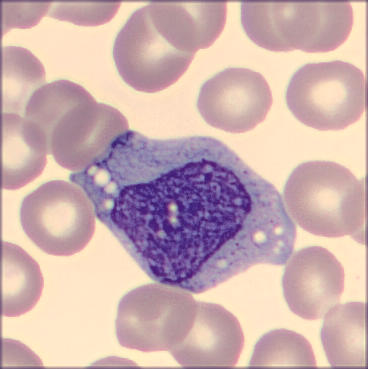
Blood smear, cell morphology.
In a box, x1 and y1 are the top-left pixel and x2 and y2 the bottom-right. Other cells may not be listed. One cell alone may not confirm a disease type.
Monocyte: x1=74 y1=128 x2=293 y2=295